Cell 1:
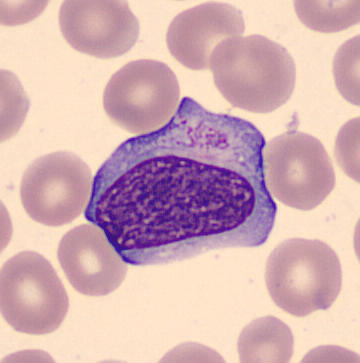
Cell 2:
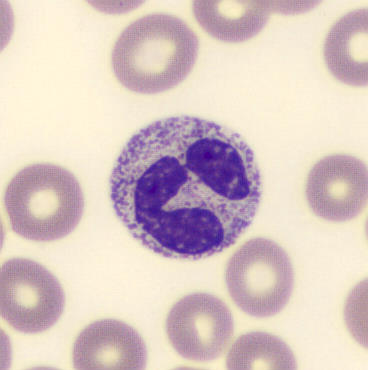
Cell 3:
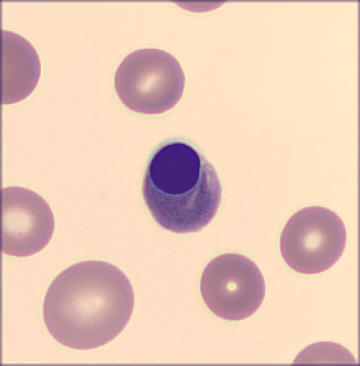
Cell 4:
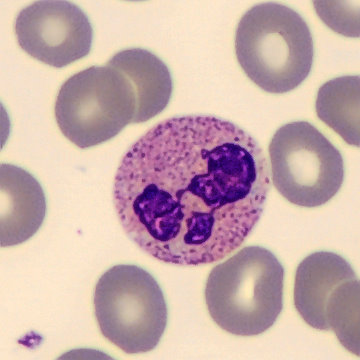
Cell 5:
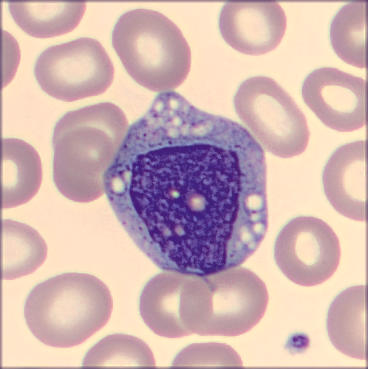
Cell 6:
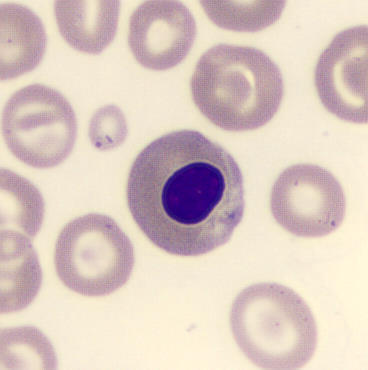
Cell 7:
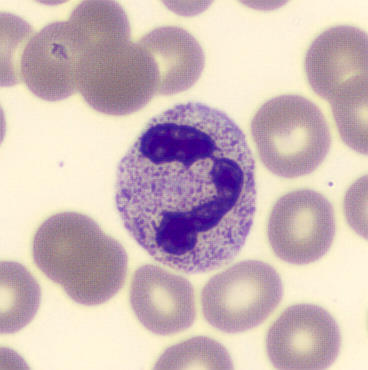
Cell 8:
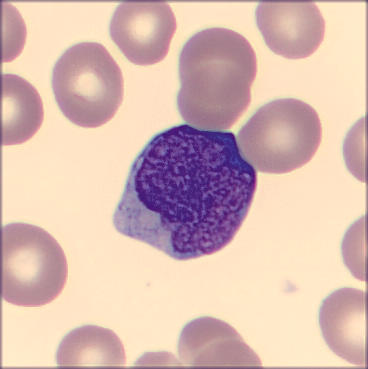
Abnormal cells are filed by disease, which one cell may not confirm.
Stained blood films; one typed cell per picture, not always from one patient.
Cell 1: large granular lymphocyte
Cell 2: neutrophil
Cell 3: erythroblast
Cell 4: neutrophil
Cell 5: monocyte
Cell 6: erythroblast
Cell 7: neutrophil
Cell 8: myeloblast